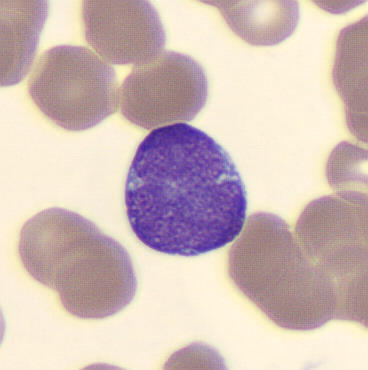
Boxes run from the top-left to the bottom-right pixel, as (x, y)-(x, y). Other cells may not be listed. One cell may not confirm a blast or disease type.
Stained blood film.
Undifferentiated blast: (121, 121)-(250, 260)